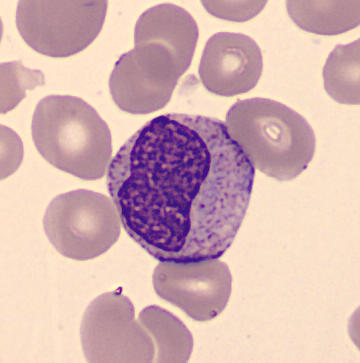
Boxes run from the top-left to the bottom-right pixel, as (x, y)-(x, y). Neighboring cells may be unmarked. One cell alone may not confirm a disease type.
Microscope photo of a blood film.
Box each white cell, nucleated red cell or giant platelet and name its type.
Metamyelocyte: (105, 112)-(255, 265)